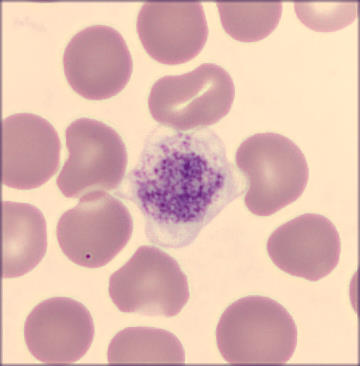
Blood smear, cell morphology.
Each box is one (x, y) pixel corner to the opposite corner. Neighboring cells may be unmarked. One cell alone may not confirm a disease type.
Giant platelet: (129, 127) to (236, 247)